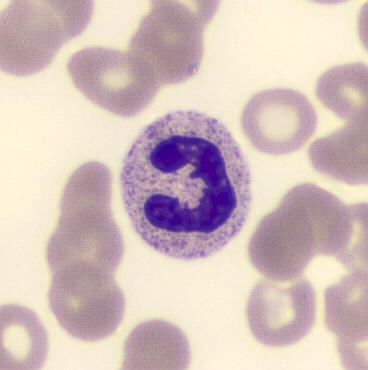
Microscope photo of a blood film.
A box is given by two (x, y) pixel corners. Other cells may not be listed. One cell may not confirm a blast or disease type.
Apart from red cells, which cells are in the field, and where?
Neutrophil: (118, 106)-(255, 261)